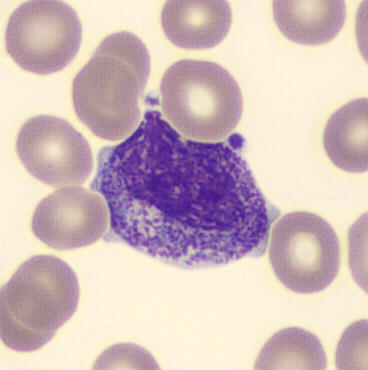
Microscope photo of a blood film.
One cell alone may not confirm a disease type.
Promyelocyte.